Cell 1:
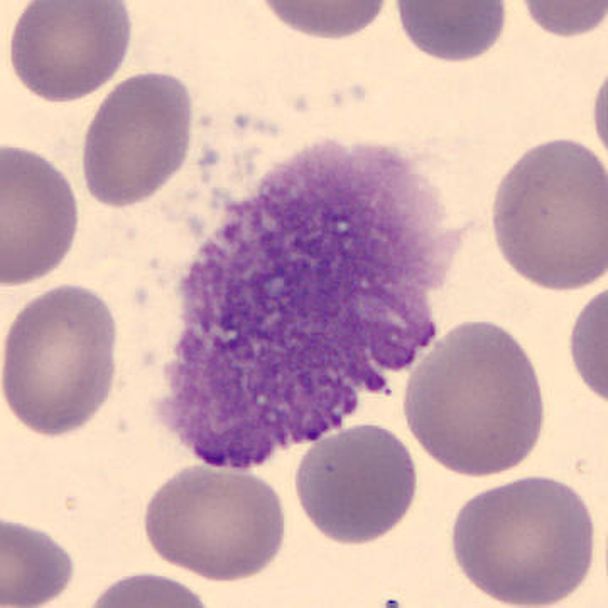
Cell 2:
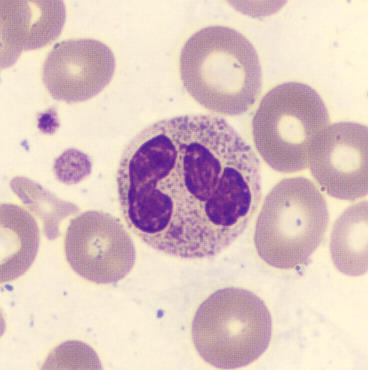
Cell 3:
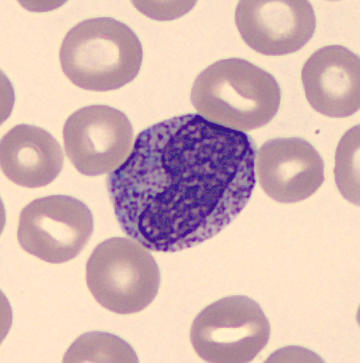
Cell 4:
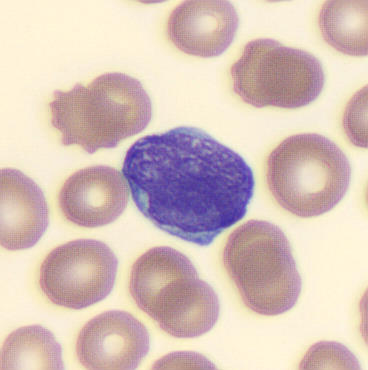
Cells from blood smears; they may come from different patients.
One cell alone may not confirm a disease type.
Cell 1: lysed cell
Cell 2: neutrophil
Cell 3: metamyelocyte
Cell 4: lymphoblast